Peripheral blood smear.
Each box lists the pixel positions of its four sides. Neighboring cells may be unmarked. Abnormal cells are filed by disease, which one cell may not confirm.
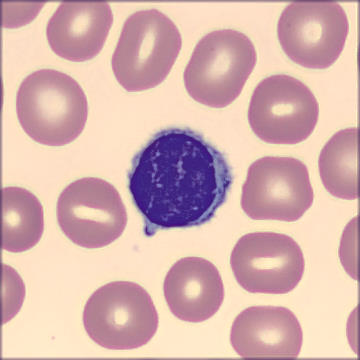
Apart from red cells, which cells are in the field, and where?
Chronic lymphocytic leukemia cell: left=127, top=123, right=233, bottom=232